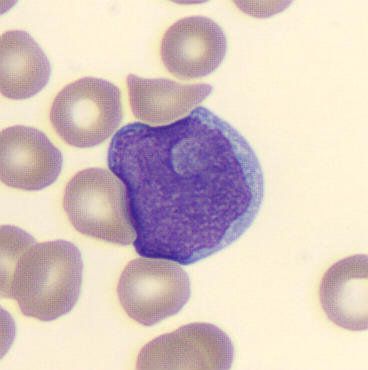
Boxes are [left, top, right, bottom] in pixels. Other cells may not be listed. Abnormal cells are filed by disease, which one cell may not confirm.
Microscope photo of a blood film.
[105, 106, 269, 269]: undifferentiated blast